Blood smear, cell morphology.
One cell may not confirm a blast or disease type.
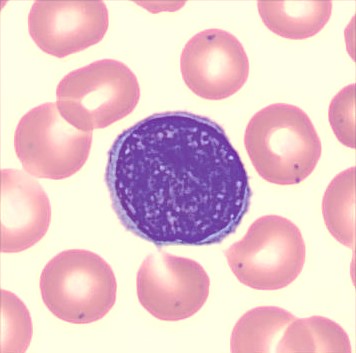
Cell type: Sézary cell.